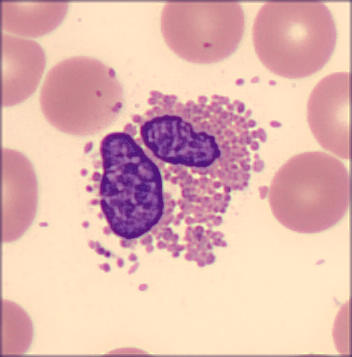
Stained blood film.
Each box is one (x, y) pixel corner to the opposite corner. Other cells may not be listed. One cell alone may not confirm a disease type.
(89, 88) to (260, 285): eosinophil